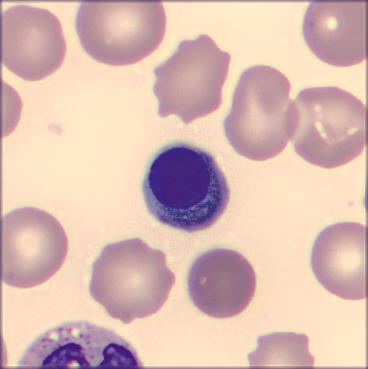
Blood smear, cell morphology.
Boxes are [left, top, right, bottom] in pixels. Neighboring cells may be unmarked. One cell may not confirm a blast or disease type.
Erythroblast: [139, 139, 230, 232]